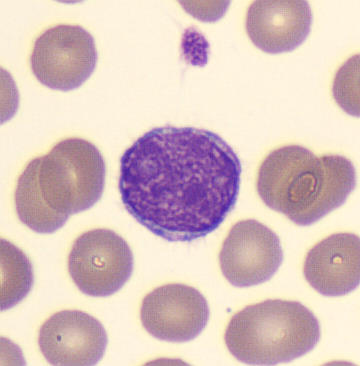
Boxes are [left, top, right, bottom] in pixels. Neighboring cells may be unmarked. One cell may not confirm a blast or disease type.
Stained blood film.
Mantle cell lymphoma cell: [115, 120, 243, 247]